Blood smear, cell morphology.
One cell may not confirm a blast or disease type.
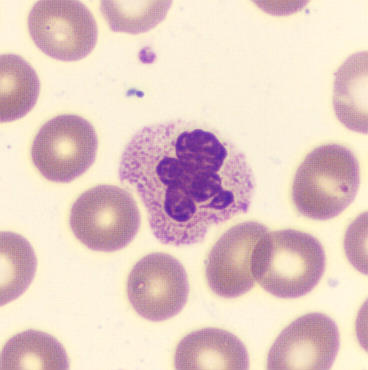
Neutrophil.